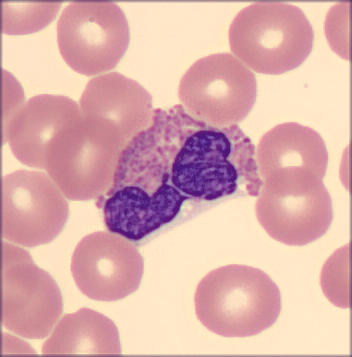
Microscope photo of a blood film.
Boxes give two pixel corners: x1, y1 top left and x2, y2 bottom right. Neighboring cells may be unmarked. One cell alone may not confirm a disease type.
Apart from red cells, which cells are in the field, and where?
Eosinophil: x1=101 y1=102 x2=261 y2=244